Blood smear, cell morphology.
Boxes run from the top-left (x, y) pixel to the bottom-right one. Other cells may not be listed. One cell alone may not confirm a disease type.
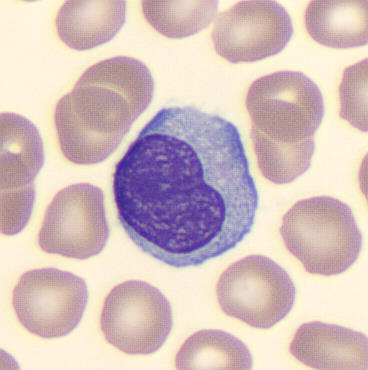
Hyperbasophilic/activated lymphocyte: (110, 103) to (260, 270)